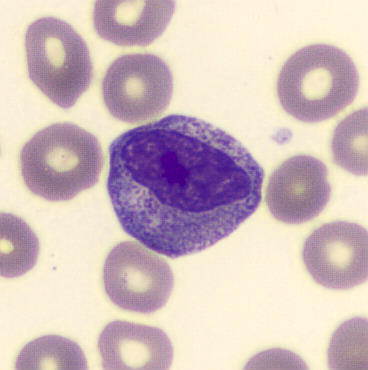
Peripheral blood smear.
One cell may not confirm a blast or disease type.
This is a promyelocyte.